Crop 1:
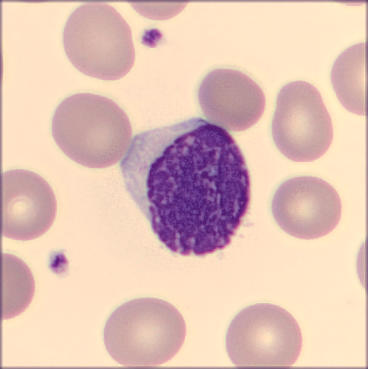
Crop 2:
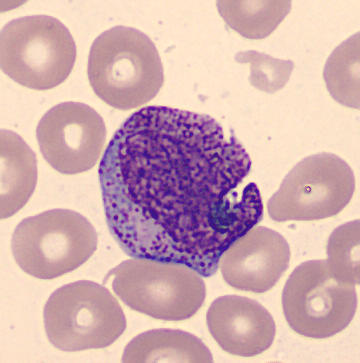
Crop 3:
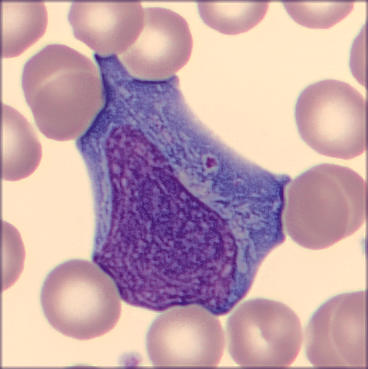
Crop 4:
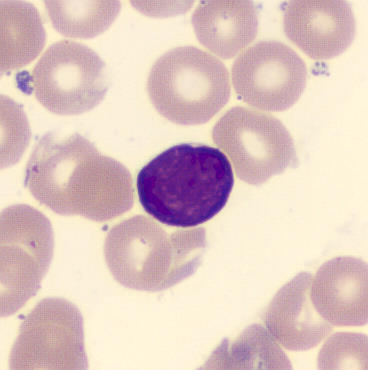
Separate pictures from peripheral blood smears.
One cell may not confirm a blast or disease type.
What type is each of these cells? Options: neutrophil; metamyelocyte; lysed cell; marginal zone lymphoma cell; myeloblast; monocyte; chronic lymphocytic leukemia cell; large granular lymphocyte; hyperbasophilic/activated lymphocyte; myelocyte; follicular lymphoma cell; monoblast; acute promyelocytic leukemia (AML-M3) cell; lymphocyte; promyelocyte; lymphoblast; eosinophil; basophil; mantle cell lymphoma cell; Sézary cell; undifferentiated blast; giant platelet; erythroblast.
Crop 1: chronic lymphocytic leukemia cell
Crop 2: promyelocyte
Crop 3: hyperbasophilic/activated lymphocyte
Crop 4: follicular lymphoma cell